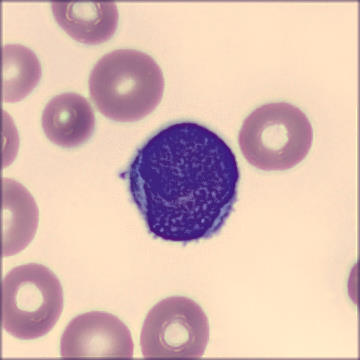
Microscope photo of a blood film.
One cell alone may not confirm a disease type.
Classified as an undifferentiated blast.